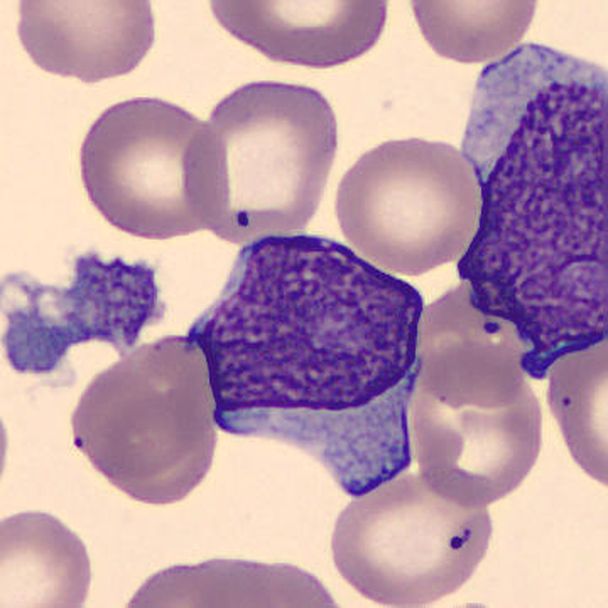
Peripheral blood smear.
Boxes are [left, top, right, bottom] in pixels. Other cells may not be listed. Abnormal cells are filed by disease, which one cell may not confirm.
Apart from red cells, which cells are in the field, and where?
Myeloblast: [190, 232, 426, 494]
Myeloblast: [451, 24, 608, 380]